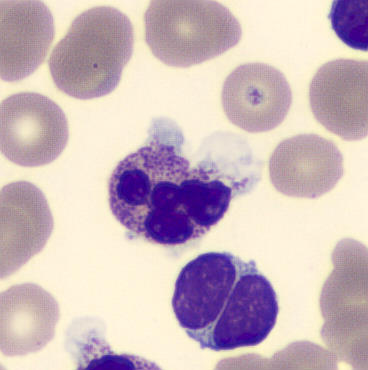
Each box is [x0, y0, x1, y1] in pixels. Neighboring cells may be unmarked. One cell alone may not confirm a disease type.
Blood smear, cell morphology.
3 cells are marked: chronic lymphocytic leukemia cell (2) and neutrophil (1).
Neutrophil: [96, 135, 244, 231]
Chronic lymphocytic leukemia cell: [169, 248, 279, 353]
Chronic lymphocytic leukemia cell: [325, 0, 368, 54]